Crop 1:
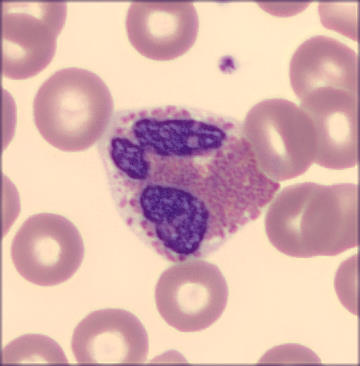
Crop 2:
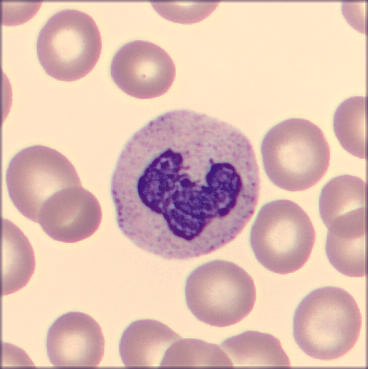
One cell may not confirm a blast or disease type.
Separate pictures from peripheral blood smears.
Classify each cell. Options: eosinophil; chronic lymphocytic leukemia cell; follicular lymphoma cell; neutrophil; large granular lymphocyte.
Crop 1: eosinophil
Crop 2: neutrophil